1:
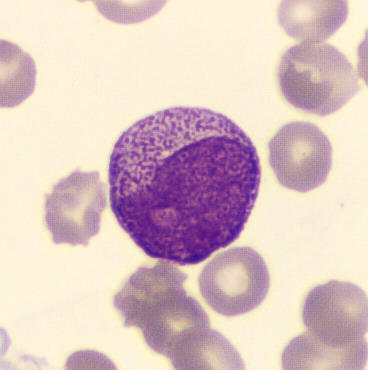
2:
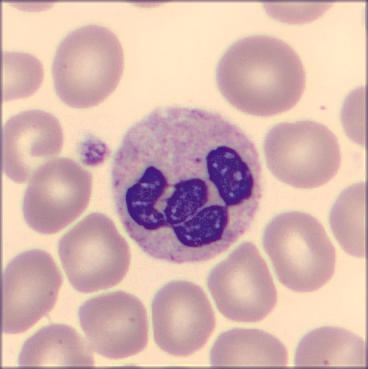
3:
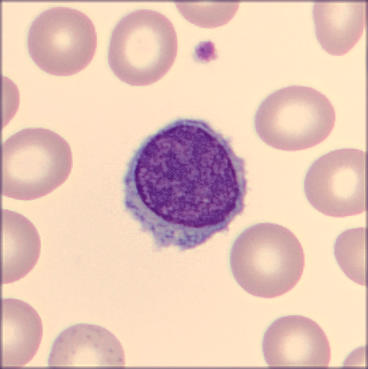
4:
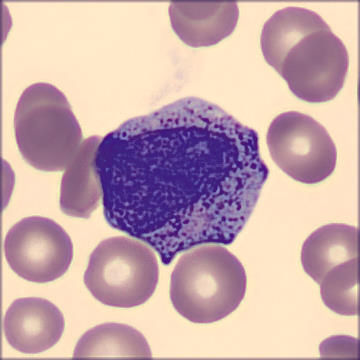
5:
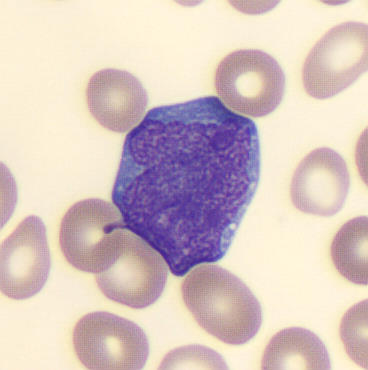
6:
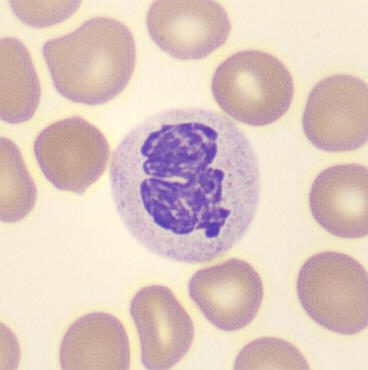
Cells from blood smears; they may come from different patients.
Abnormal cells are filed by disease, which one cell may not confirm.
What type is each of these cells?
1: acute promyelocytic leukemia (AML-M3) cell
2: neutrophil
3: marginal zone lymphoma cell
4: acute promyelocytic leukemia (AML-M3) cell
5: undifferentiated blast
6: neutrophil